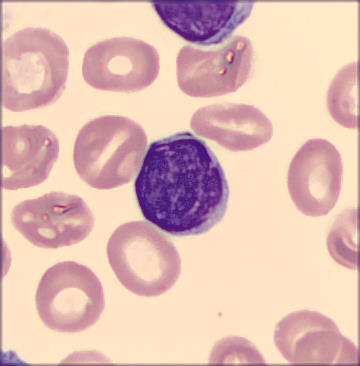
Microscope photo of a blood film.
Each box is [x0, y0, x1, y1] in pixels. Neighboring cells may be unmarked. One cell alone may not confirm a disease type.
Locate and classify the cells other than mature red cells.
Chronic lymphocytic leukemia cell: [0, 345, 37, 364]
Chronic lymphocytic leukemia cell: [132, 129, 230, 237]